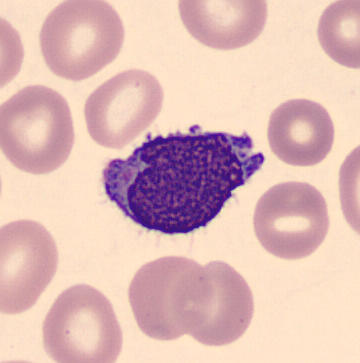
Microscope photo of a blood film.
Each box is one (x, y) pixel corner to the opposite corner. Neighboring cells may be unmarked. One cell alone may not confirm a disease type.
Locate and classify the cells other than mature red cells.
Marginal zone lymphoma cell: (100, 123) to (261, 237)